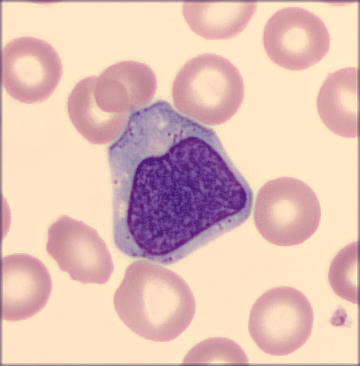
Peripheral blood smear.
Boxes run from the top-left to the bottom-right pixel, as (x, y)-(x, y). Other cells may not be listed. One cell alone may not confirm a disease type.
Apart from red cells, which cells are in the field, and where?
Hyperbasophilic/activated lymphocyte: (105, 100)-(251, 264)